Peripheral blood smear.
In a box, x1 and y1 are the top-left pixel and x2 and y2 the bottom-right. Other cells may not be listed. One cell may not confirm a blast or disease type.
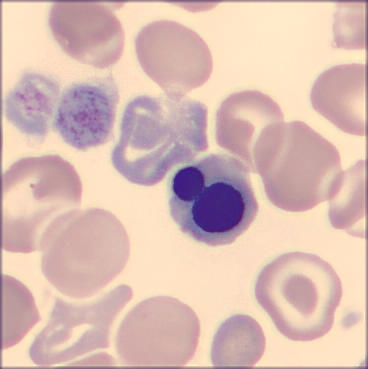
x1=166 y1=154 x2=257 y2=247: erythroblast